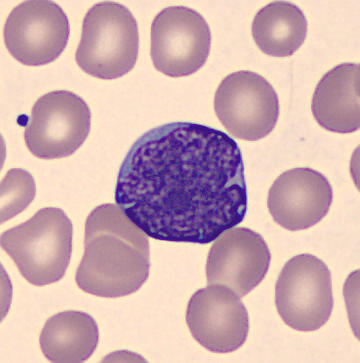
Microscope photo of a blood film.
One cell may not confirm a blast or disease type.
This is a lymphoblast.